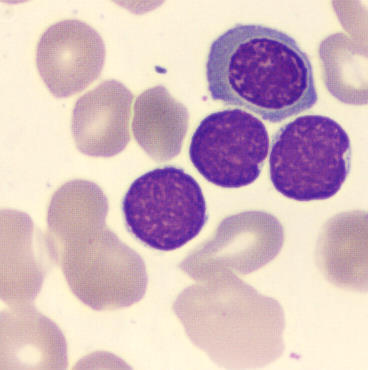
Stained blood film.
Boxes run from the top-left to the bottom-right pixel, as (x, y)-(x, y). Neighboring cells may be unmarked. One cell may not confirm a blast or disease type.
4 cells are marked: follicular lymphoma cell (3) and erythroblast (1).
Follicular lymphoma cell: (120, 163)-(208, 251)
Follicular lymphoma cell: (178, 100)-(268, 192)
Erythroblast: (199, 15)-(318, 107)
Follicular lymphoma cell: (265, 100)-(345, 209)